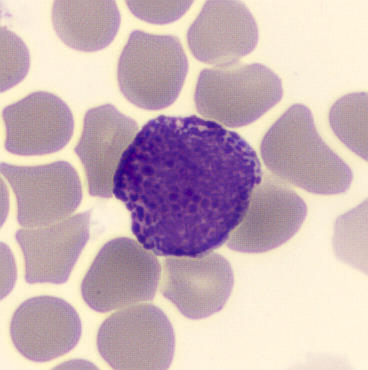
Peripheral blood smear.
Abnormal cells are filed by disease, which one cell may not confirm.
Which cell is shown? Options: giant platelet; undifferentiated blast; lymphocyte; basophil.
Basophil.